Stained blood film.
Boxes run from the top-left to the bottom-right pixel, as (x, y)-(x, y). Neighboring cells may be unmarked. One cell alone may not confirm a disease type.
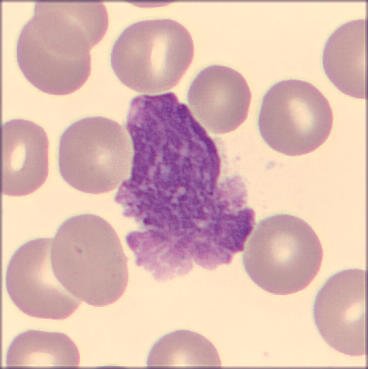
Lysed cell: (113, 90)-(251, 284)